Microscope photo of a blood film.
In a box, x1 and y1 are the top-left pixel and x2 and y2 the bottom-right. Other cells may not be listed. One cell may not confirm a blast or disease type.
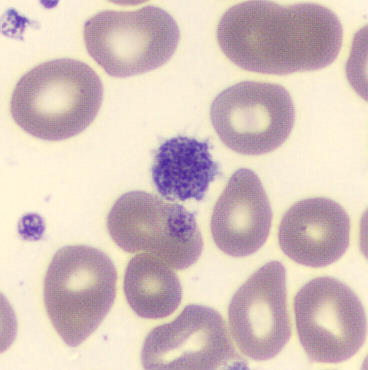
Giant platelet: x1=154 y1=125 x2=222 y2=195